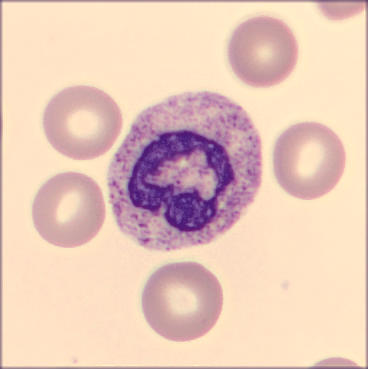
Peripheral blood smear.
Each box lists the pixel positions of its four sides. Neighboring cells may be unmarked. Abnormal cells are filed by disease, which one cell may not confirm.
Neutrophil: left=105, top=89, right=262, bottom=252